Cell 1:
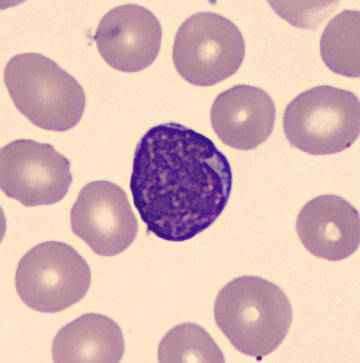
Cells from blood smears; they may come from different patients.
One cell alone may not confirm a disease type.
Lymphoblast.
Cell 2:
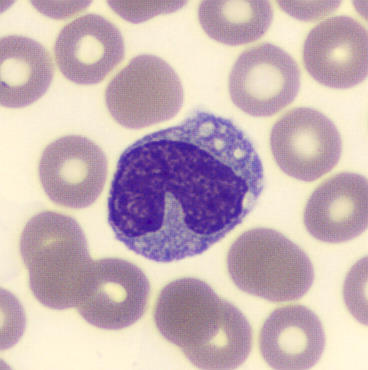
Monocyte.
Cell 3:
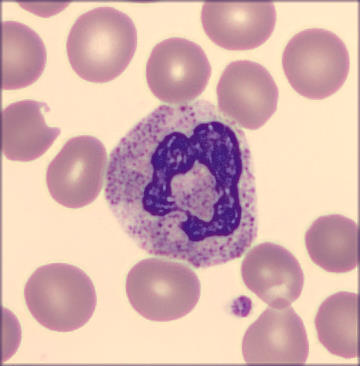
Neutrophil.
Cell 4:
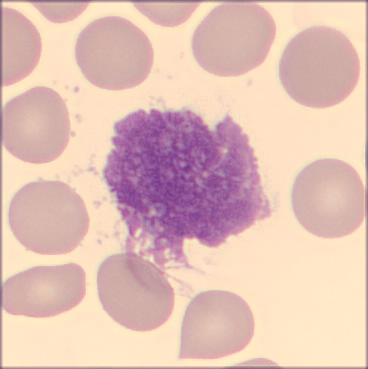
Lysed cell.
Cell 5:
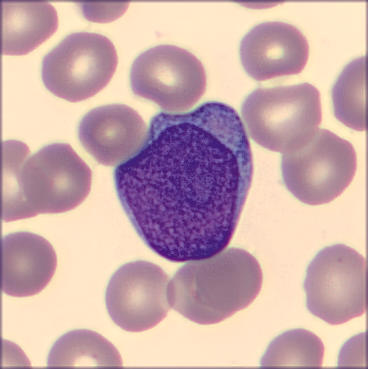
Myeloblast.
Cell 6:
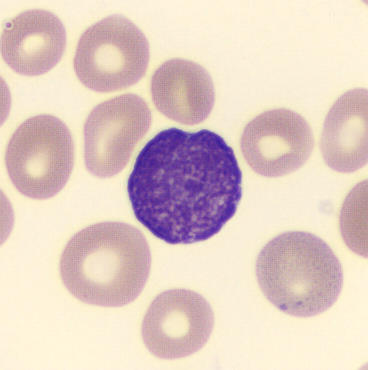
Mantle cell lymphoma cell.